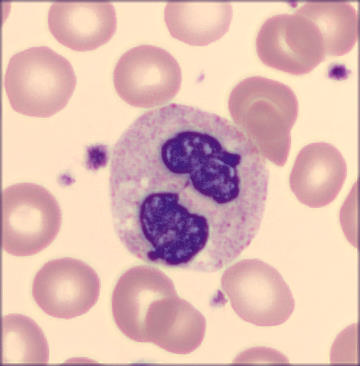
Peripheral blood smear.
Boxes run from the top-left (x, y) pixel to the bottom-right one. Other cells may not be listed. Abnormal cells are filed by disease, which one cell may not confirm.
Neutrophil: (106, 101) to (270, 274)